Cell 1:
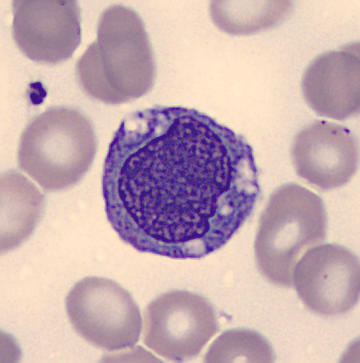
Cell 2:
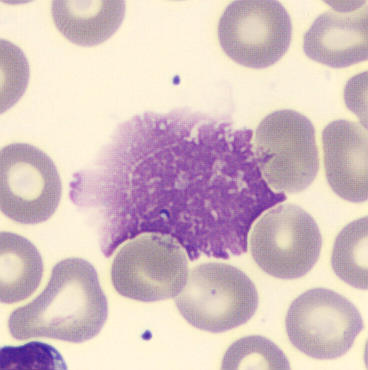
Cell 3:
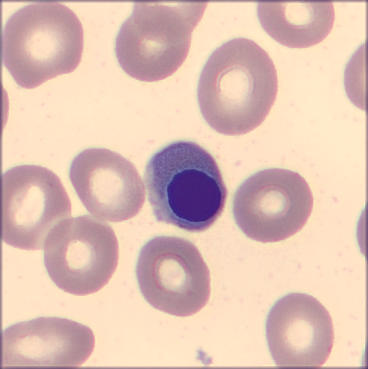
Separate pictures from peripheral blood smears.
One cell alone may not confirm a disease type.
Cell 1: monoblast
Cell 2: lysed cell
Cell 3: erythroblast